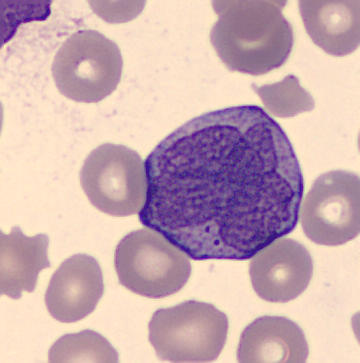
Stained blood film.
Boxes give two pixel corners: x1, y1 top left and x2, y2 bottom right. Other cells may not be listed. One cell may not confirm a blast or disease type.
Acute promyelocytic leukemia (AML-M3) cell: x1=132 y1=105 x2=306 y2=262